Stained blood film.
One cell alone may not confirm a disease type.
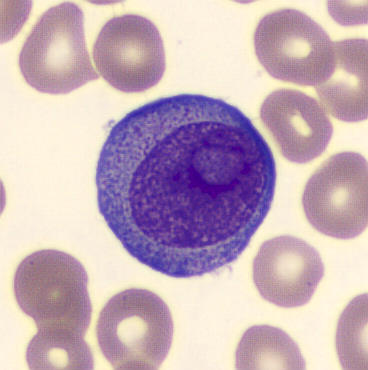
Monoblast.